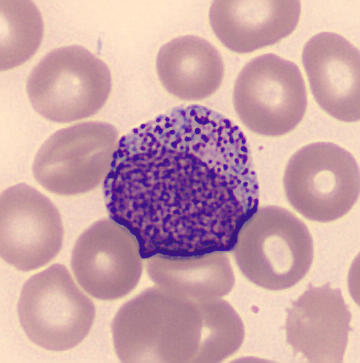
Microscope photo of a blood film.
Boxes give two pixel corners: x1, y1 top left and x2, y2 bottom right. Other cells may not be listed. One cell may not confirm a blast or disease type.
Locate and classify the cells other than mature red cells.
Promyelocyte: x1=101 y1=104 x2=259 y2=264